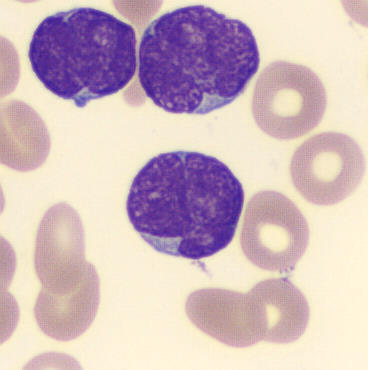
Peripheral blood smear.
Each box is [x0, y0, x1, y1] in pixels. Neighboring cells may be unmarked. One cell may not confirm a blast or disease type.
3 cells are marked: mantle cell lymphoma cell (3).
[28, 4, 139, 108]: mantle cell lymphoma cell
[125, 145, 246, 260]: mantle cell lymphoma cell
[135, 2, 259, 117]: mantle cell lymphoma cell